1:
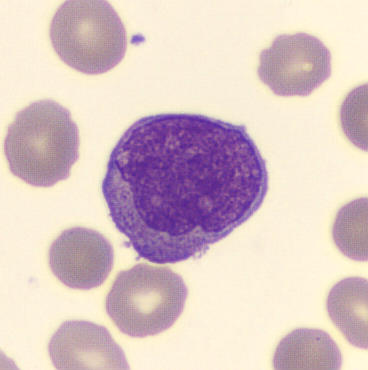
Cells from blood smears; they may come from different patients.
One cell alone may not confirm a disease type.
Acute promyelocytic leukemia (AML-M3) cell.
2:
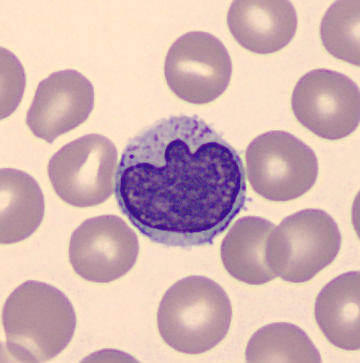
Large granular lymphocyte.
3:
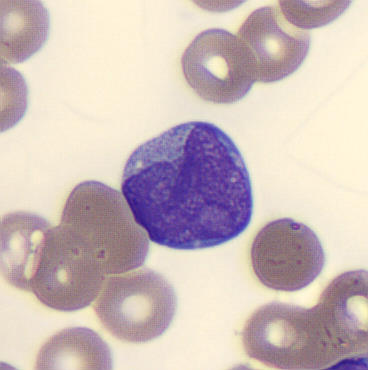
Myeloblast.
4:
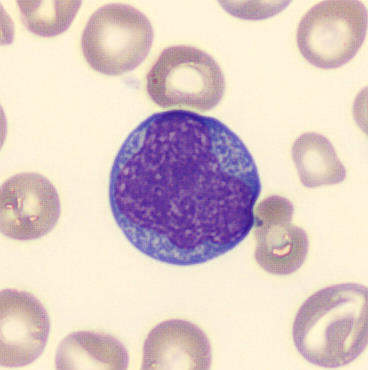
Hyperbasophilic/activated lymphocyte.